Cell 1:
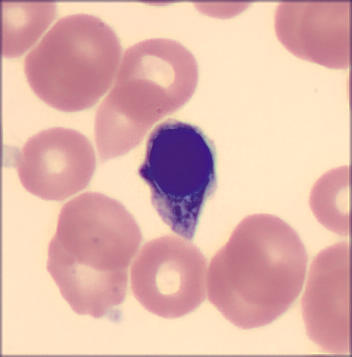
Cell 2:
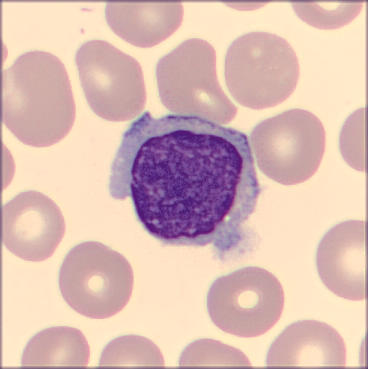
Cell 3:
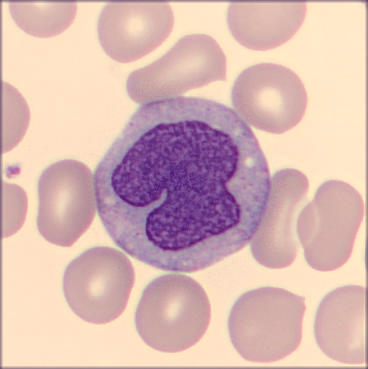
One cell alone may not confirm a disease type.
Separate pictures from peripheral blood smears.
Cell 1: erythroblast
Cell 2: chronic lymphocytic leukemia cell
Cell 3: monocyte